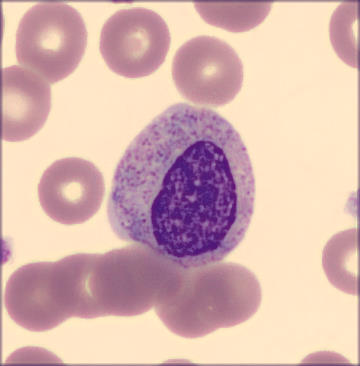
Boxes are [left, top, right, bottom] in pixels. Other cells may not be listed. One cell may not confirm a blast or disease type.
Stained blood film.
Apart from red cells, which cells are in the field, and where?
Myelocyte: [107, 104, 257, 269]